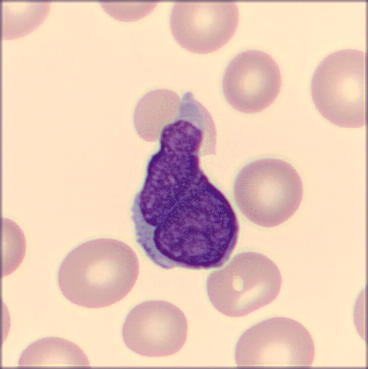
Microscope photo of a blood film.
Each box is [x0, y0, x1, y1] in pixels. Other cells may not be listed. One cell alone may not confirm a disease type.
[130, 92, 235, 273]: Sézary cell